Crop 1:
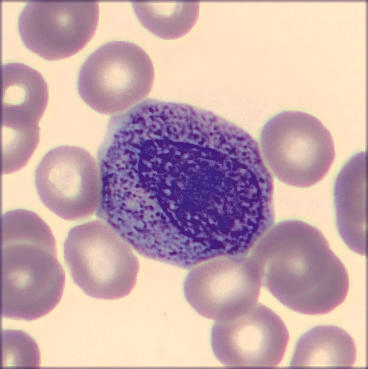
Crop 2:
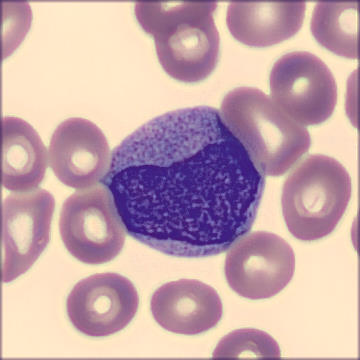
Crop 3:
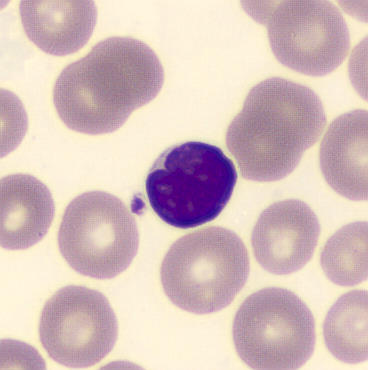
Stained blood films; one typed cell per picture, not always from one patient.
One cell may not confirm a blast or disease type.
Crop 1: myelocyte
Crop 2: acute promyelocytic leukemia (AML-M3) cell
Crop 3: follicular lymphoma cell